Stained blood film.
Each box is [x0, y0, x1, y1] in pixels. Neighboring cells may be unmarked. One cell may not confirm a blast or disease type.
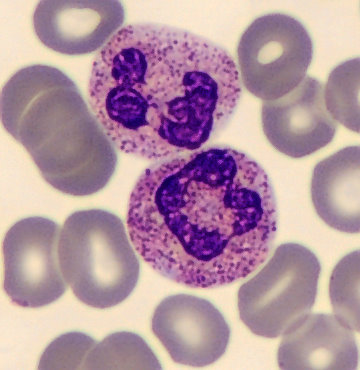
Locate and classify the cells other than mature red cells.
Neutrophil: [86, 20, 240, 162]
Neutrophil: [125, 142, 280, 290]